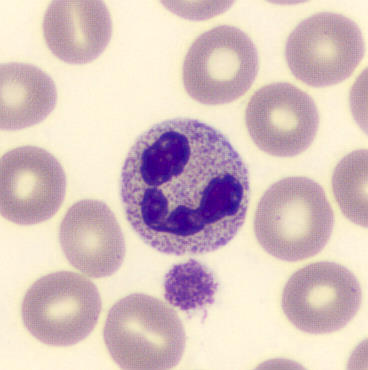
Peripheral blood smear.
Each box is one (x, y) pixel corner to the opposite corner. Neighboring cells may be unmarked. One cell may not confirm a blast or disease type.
Neutrophil: (117, 116) to (254, 259)